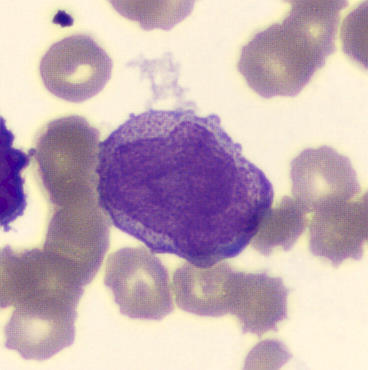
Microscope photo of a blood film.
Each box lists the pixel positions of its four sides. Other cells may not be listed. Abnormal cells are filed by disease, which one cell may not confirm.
Acute promyelocytic leukemia (AML-M3) cell: left=93, top=102, right=276, bottom=269